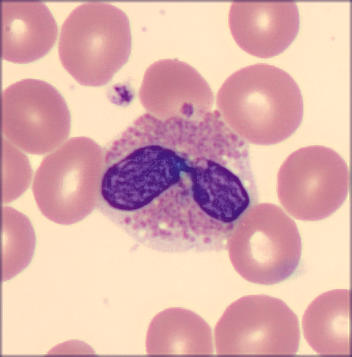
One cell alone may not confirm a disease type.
Stained blood film.
Eosinophil.